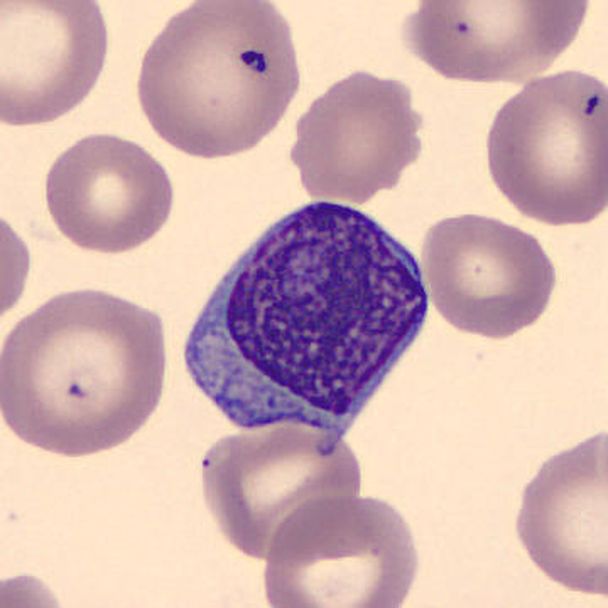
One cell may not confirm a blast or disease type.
Microscope photo of a blood film.
The cell is a myeloblast.